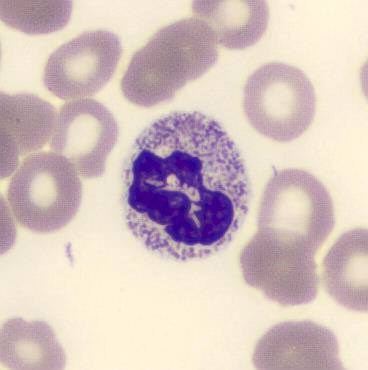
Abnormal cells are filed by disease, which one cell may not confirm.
Peripheral blood smear.
This is a neutrophil.